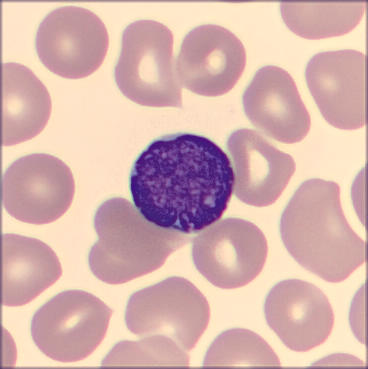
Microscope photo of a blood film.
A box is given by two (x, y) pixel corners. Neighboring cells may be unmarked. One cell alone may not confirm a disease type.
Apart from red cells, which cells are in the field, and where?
Lymphoblast: (127, 129)-(235, 234)